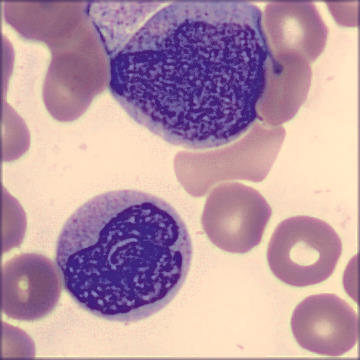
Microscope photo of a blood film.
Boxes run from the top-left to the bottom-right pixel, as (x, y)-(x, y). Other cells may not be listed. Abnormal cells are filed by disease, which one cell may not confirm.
(98, 2)-(273, 149): acute promyelocytic leukemia (AML-M3) cell